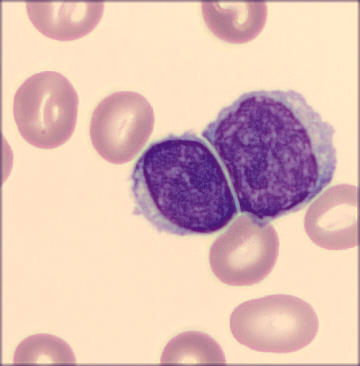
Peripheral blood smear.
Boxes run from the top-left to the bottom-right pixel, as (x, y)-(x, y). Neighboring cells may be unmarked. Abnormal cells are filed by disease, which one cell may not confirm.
Chronic lymphocytic leukemia cell: (128, 131)-(236, 238)
Chronic lymphocytic leukemia cell: (204, 88)-(334, 218)